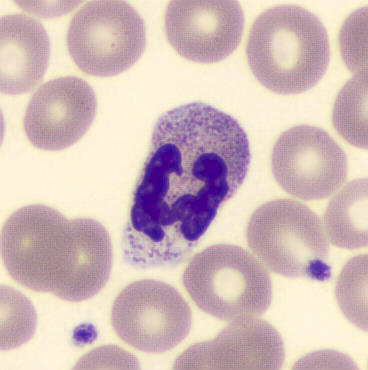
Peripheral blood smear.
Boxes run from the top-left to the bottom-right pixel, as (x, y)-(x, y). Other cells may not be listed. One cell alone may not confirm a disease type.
Neutrophil: (122, 101)-(252, 269)